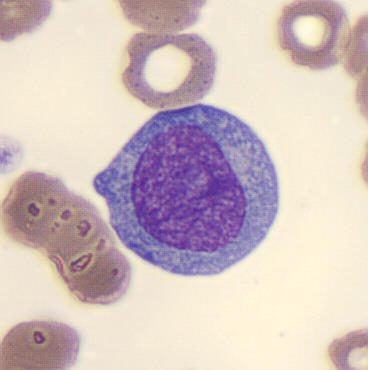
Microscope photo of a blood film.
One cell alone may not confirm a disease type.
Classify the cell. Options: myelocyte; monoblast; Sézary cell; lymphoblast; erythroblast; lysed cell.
Monoblast.